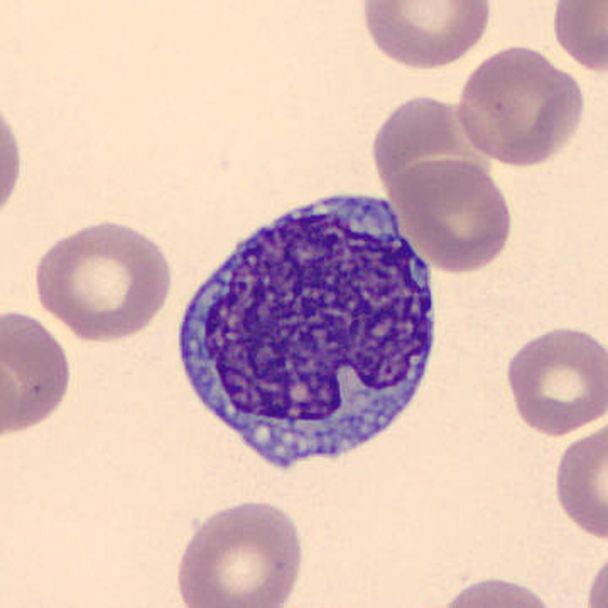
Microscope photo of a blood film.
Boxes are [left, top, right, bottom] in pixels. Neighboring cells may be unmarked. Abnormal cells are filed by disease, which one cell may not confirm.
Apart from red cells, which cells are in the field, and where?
Monoblast: [177, 192, 440, 468]